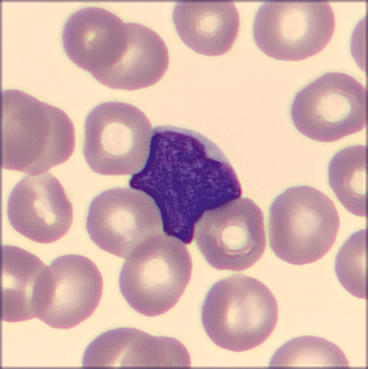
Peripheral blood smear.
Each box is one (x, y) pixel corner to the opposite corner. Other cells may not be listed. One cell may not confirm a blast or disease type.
Follicular lymphoma cell: (129, 124) to (242, 243)